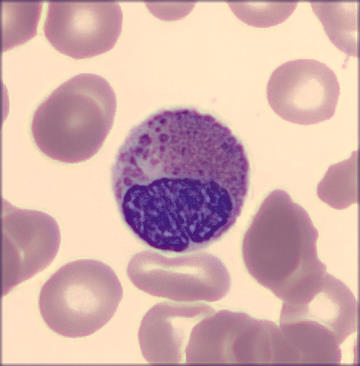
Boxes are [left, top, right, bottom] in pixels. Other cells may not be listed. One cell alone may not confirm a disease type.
Stained blood film.
[109, 103, 252, 255]: eosinophil